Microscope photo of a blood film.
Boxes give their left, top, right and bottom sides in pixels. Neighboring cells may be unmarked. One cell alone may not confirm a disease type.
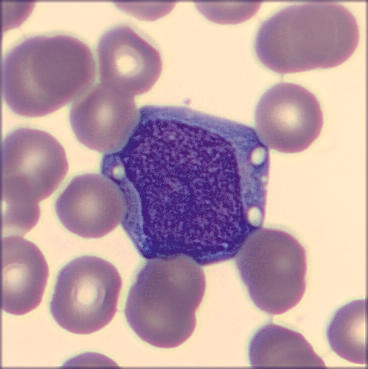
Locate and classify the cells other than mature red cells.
Lymphoblast: left=98, top=104, right=267, bottom=268